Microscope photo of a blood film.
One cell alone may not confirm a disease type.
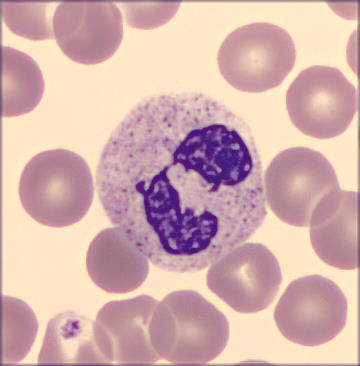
Neutrophil.